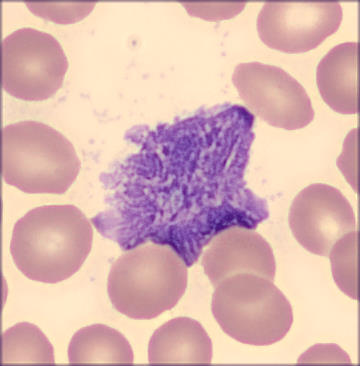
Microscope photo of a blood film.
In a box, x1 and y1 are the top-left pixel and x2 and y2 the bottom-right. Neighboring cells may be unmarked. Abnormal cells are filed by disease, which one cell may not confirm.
x1=93 y1=104 x2=263 y2=269: lysed cell